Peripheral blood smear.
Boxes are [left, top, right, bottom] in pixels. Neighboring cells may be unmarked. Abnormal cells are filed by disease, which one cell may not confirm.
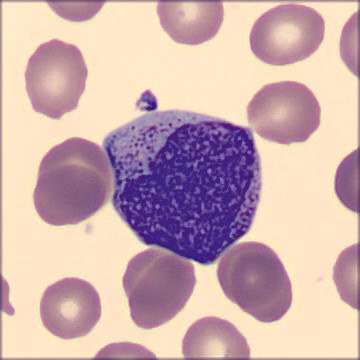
Acute promyelocytic leukemia (AML-M3) cell: [103, 106, 265, 265]